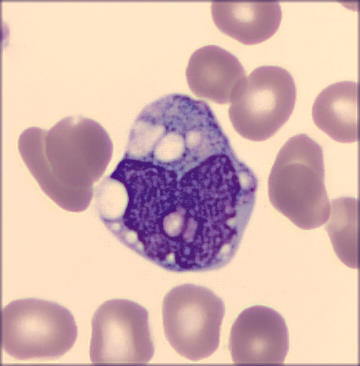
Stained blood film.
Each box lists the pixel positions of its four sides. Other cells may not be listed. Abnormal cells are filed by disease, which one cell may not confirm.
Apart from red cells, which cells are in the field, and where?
Monocyte: left=95, top=92, right=258, bottom=276